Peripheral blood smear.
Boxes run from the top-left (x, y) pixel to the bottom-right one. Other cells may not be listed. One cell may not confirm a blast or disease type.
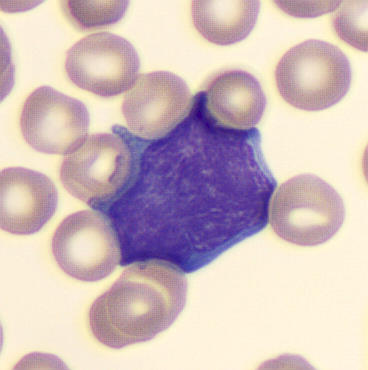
(89, 97) to (282, 279): lymphoblast